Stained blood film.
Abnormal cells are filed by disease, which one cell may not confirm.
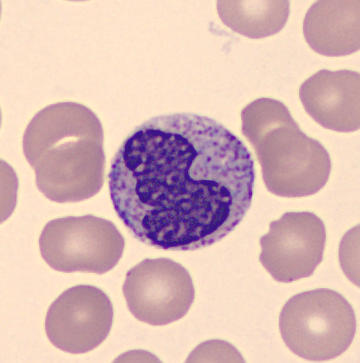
Classified as a metamyelocyte.